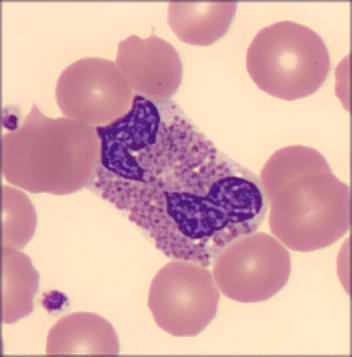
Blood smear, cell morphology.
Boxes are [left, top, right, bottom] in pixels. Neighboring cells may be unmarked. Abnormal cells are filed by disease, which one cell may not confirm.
[87, 93, 262, 269]: eosinophil